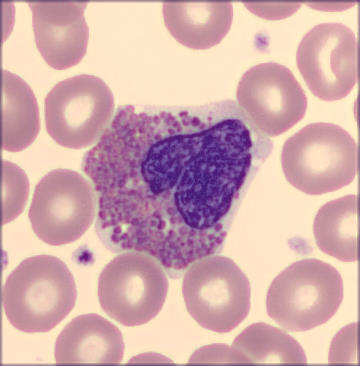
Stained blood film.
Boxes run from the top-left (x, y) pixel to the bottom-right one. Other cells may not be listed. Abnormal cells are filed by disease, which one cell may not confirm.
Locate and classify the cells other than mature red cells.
Eosinophil: (82, 99) to (267, 275)